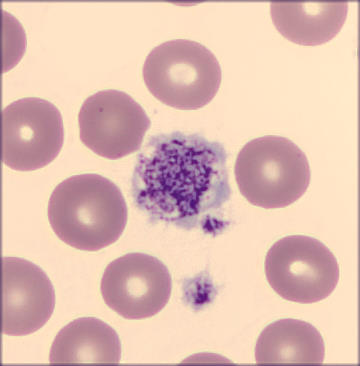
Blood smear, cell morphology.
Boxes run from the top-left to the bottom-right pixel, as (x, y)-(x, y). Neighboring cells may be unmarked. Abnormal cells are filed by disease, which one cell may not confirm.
(130, 130)-(230, 231): giant platelet